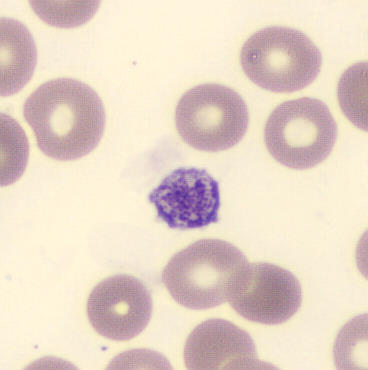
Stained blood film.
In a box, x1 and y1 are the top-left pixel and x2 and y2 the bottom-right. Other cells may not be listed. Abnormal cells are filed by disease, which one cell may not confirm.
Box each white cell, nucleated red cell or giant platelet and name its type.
Giant platelet: x1=148 y1=166 x2=221 y2=230